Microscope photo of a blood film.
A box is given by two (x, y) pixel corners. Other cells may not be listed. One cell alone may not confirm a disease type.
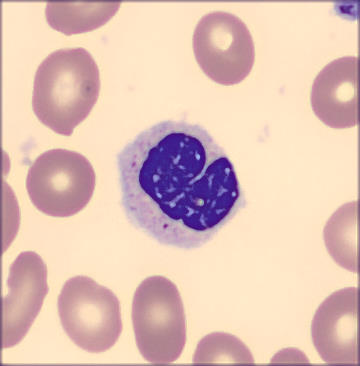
Neutrophil: (115, 118)-(243, 250)